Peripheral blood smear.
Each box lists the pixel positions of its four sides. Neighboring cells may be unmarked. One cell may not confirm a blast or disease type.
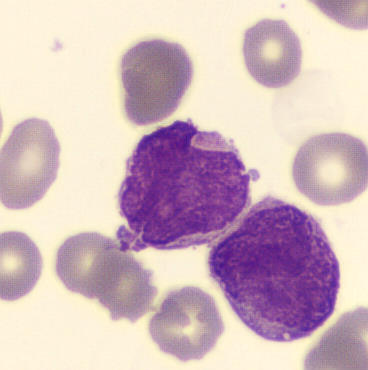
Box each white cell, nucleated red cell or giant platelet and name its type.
Acute promyelocytic leukemia (AML-M3) cell: left=116, top=115, right=251, bottom=254
Acute promyelocytic leukemia (AML-M3) cell: left=207, top=196, right=341, bottom=342